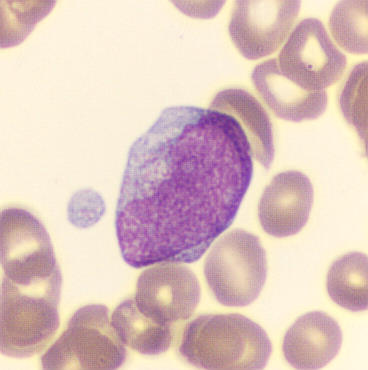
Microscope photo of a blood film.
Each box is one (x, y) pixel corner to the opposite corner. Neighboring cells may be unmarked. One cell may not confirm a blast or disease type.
(111, 105) to (254, 269): acute promyelocytic leukemia (AML-M3) cell